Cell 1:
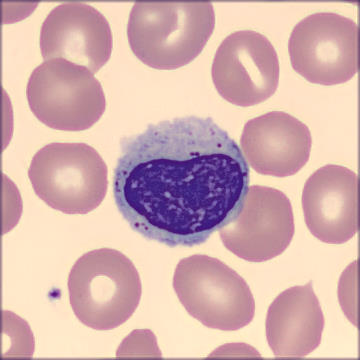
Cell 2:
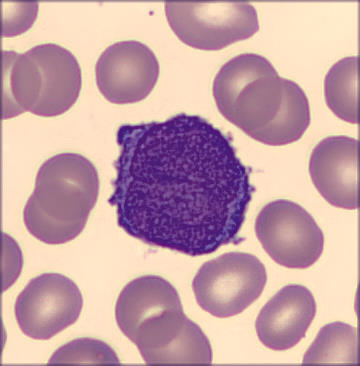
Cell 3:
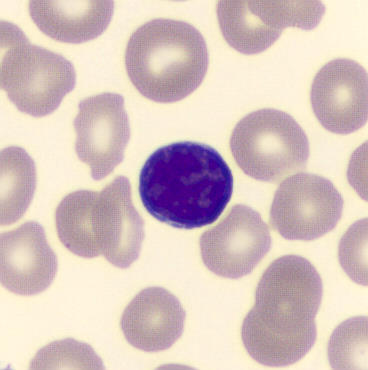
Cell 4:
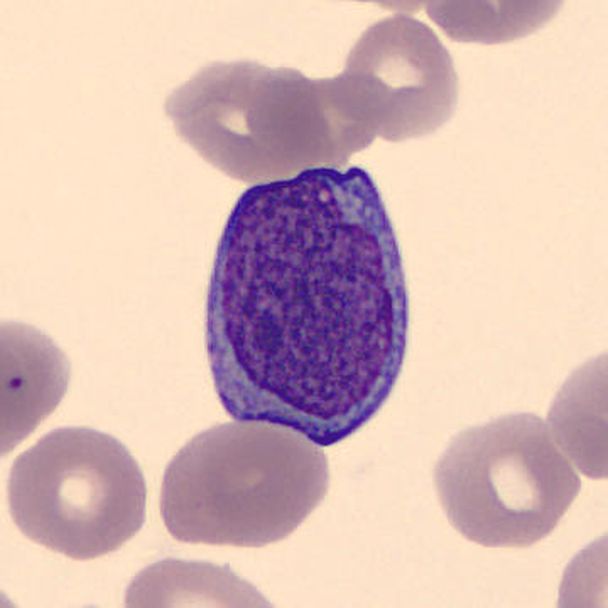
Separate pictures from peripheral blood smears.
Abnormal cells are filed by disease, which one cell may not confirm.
Cell 1: large granular lymphocyte
Cell 2: acute promyelocytic leukemia (AML-M3) cell
Cell 3: chronic lymphocytic leukemia cell
Cell 4: myeloblast